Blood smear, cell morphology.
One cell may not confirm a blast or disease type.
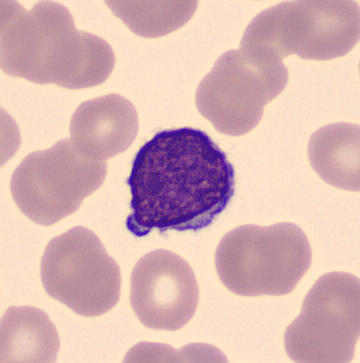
Cell type: marginal zone lymphoma cell.